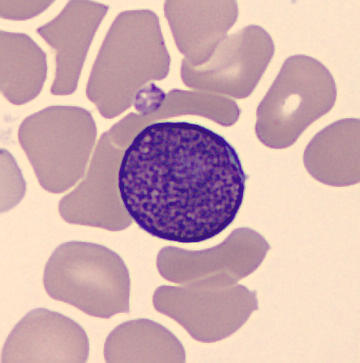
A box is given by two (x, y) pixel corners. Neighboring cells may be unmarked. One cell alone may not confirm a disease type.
Stained blood film.
(115, 86)-(249, 248): undifferentiated blast